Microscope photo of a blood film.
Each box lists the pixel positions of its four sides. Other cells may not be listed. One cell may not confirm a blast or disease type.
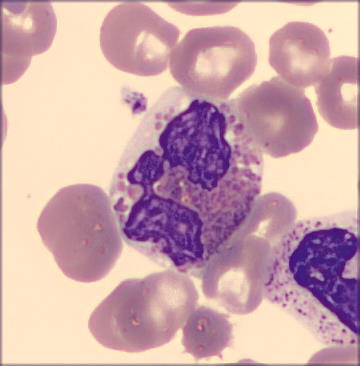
Eosinophil: left=109, top=89, right=262, bottom=279
Eosinophil: left=263, top=208, right=359, bottom=351